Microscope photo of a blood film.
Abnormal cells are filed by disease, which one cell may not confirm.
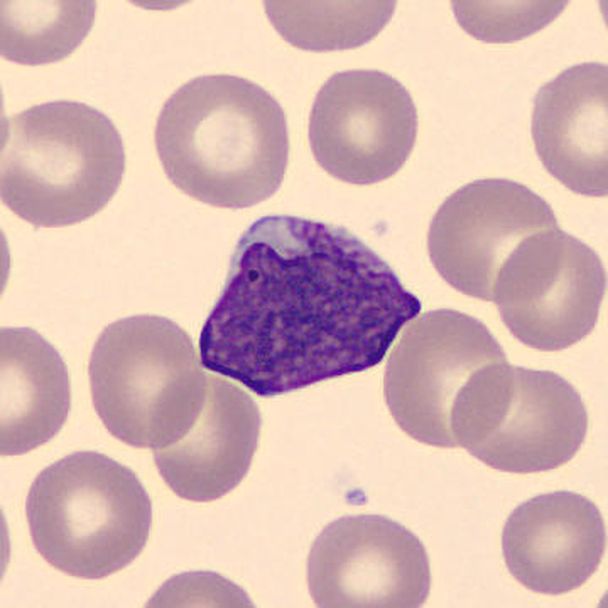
This is a follicular lymphoma cell.